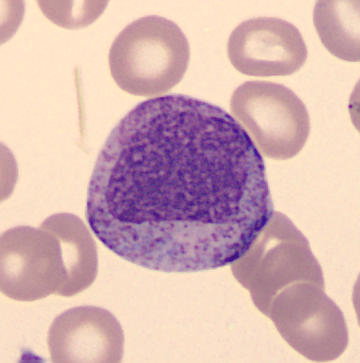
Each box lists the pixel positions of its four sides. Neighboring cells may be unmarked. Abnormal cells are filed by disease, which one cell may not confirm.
Microscope photo of a blood film.
left=84, top=91, right=271, bottom=275: promyelocyte